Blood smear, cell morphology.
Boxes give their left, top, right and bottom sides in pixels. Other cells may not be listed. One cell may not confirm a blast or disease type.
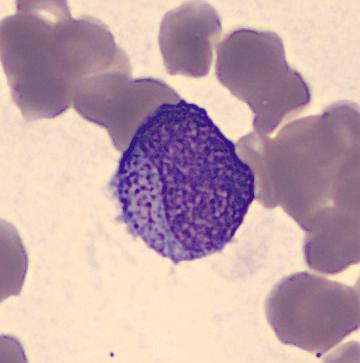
Large granular lymphocyte: left=108, top=99, right=255, bottom=263